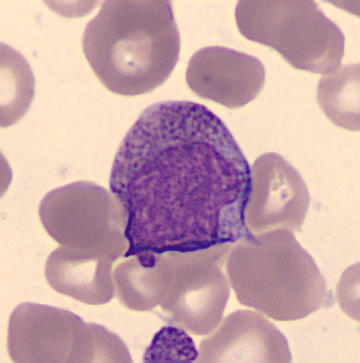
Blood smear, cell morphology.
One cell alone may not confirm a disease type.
This is a promyelocyte.